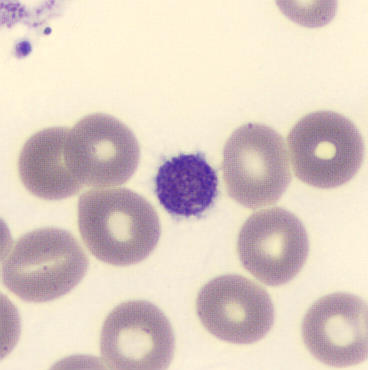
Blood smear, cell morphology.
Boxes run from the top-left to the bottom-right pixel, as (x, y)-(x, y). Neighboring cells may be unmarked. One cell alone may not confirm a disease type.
Giant platelet: (151, 152)-(220, 220)